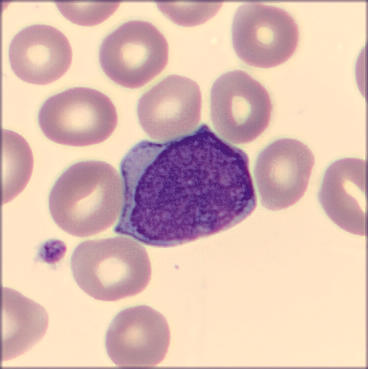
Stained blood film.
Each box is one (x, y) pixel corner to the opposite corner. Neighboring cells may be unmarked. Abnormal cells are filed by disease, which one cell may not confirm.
(116, 123) to (257, 248): myeloblast